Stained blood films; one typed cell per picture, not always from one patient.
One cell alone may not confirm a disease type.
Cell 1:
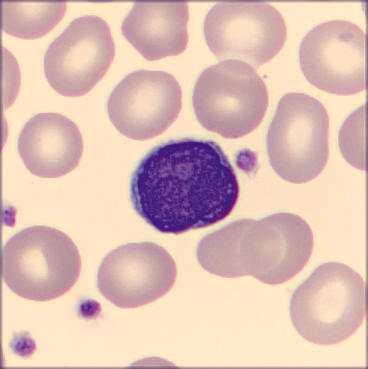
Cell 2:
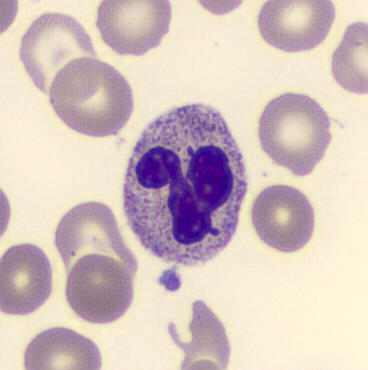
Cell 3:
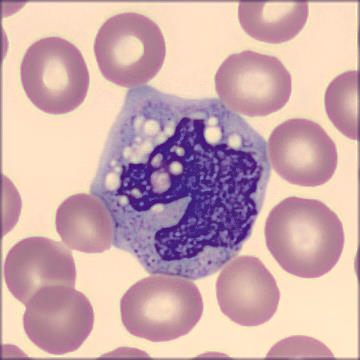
Cell 1: Sézary cell
Cell 2: neutrophil
Cell 3: monocyte